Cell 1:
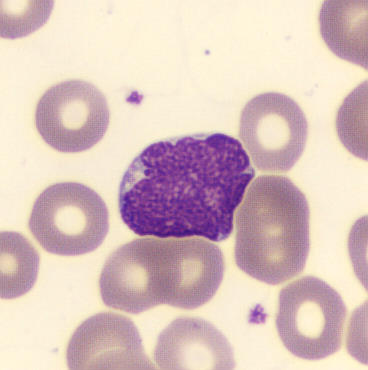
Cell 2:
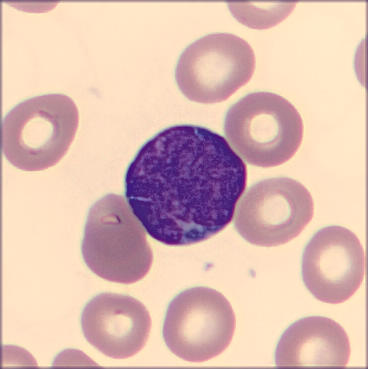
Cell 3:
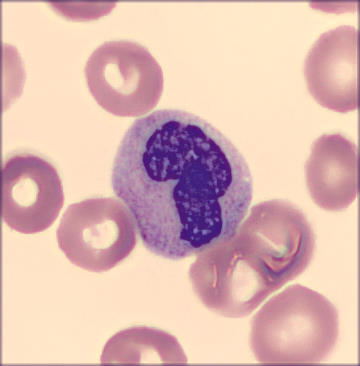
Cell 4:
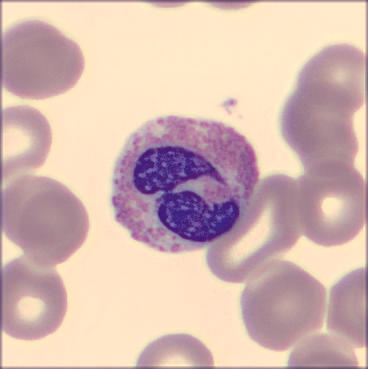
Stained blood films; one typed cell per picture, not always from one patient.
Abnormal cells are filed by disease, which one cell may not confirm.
Cell 1: undifferentiated blast or myeloblast (labeled differently on repeated readings)
Cell 2: lymphoblast
Cell 3: neutrophil
Cell 4: eosinophil